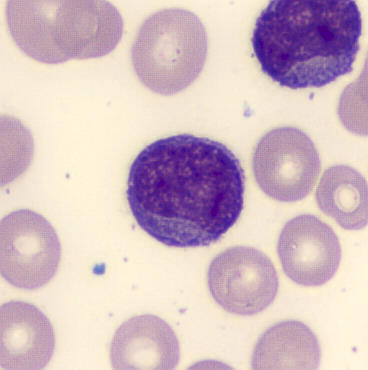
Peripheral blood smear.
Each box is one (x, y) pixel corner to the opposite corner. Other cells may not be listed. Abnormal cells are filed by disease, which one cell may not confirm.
Lymphoblast: (124, 131) to (248, 250)
Lymphoblast: (249, 0) to (362, 90)